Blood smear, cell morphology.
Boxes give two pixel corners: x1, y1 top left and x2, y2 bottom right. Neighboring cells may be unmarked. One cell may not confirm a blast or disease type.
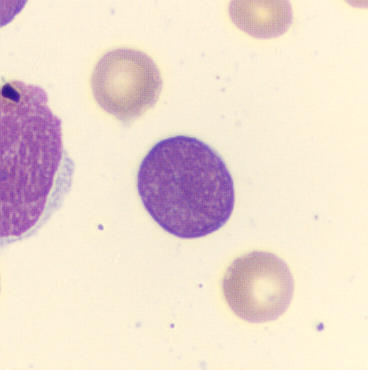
x1=0 y1=82 x2=74 y2=224: lymphoblast
x1=134 y1=133 x2=237 y2=241: lymphoblast